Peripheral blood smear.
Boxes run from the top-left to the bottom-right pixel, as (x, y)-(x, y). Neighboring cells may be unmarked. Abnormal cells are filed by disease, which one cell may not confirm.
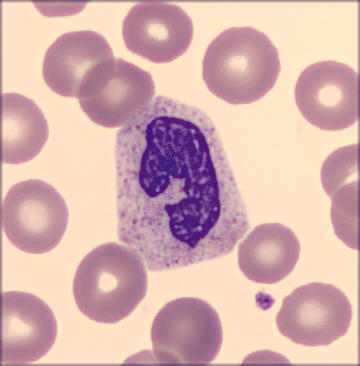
Neutrophil: (110, 95)-(247, 271)